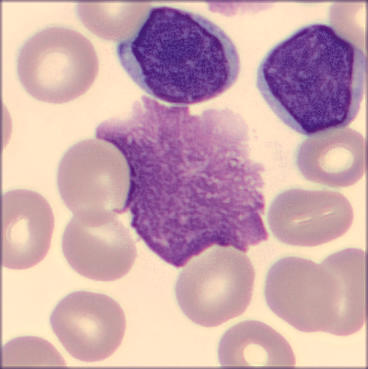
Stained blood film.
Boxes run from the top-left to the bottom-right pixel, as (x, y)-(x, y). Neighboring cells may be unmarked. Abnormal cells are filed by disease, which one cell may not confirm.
(100, 103)-(266, 269): lysed cell
(117, 4)-(241, 111): chronic lymphocytic leukemia cell
(255, 21)-(362, 136): lymphocyte
3 cells are marked: lysed cell (1), chronic lymphocytic leukemia cell (1) and lymphocyte (1).